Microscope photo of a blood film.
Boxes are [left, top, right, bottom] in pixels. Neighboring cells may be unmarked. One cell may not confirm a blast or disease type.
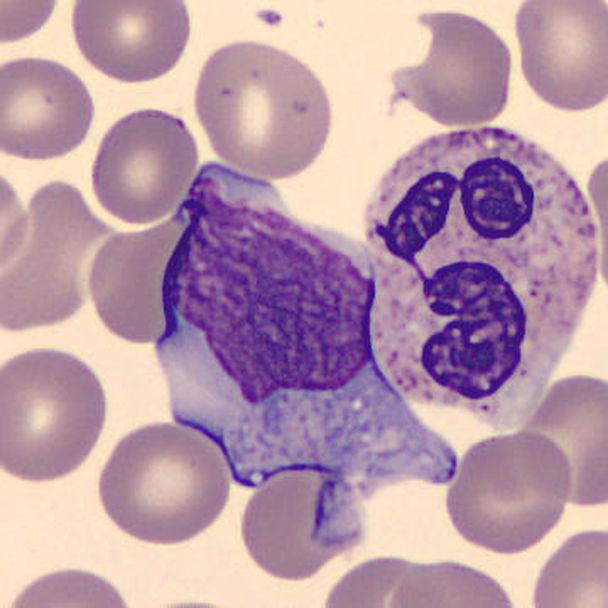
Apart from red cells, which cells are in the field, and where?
Hyperbasophilic/activated lymphocyte: [144, 134, 388, 550]
Neutrophil: [360, 124, 603, 431]